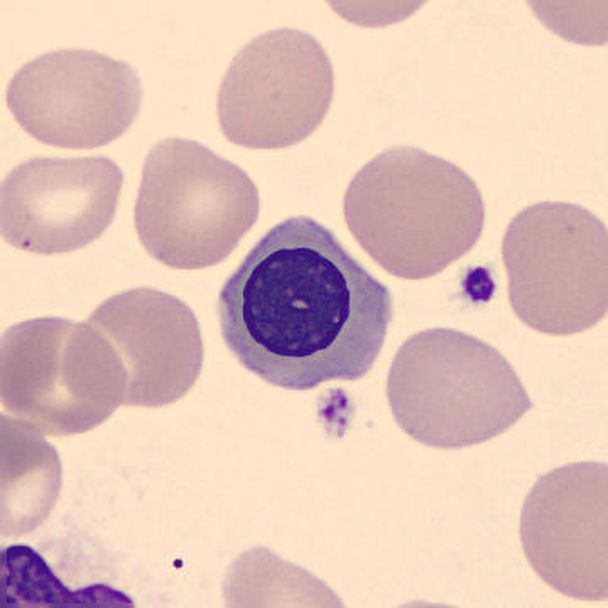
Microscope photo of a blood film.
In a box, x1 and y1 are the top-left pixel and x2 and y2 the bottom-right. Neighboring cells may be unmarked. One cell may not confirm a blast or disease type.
Erythroblast: x1=220 y1=213 x2=391 y2=392